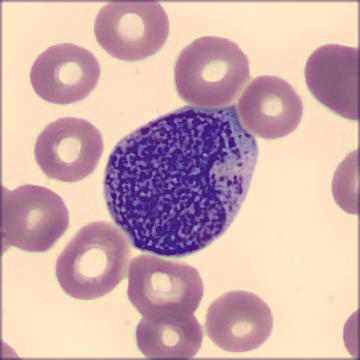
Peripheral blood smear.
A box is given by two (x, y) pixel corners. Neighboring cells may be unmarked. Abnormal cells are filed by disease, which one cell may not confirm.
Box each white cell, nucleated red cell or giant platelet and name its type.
Acute promyelocytic leukemia (AML-M3) cell: (102, 104)-(259, 257)